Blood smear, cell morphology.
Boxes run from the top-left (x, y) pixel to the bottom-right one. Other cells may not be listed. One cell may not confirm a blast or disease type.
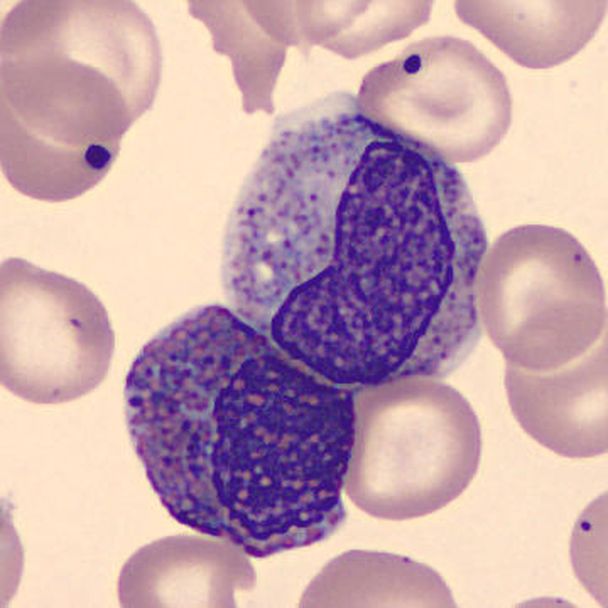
(119, 304) to (357, 560): metamyelocyte
(220, 93) to (488, 392): metamyelocyte